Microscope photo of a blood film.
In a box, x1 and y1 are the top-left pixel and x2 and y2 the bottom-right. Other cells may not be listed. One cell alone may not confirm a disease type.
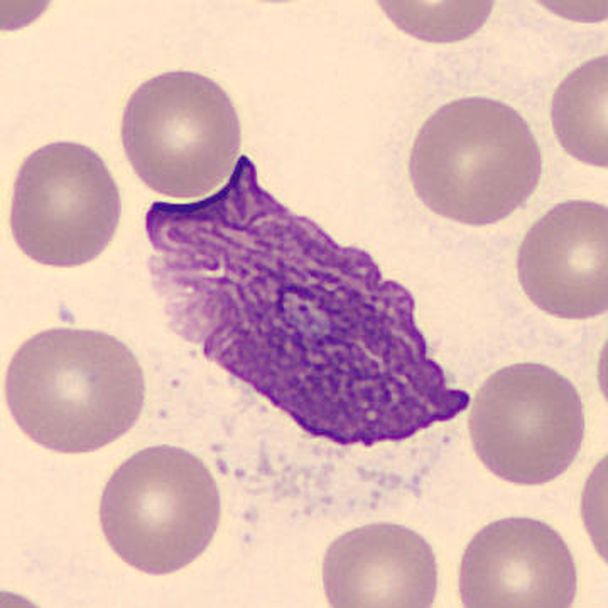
x1=149 y1=173 x2=463 y2=549: lysed cell